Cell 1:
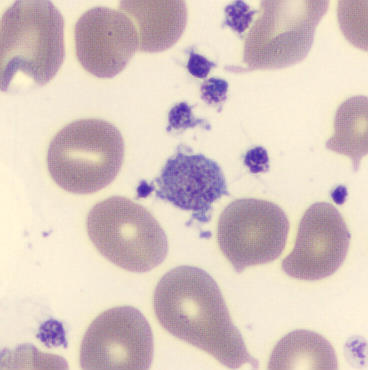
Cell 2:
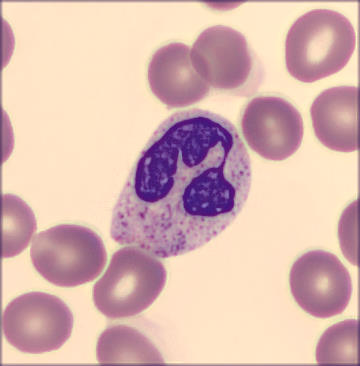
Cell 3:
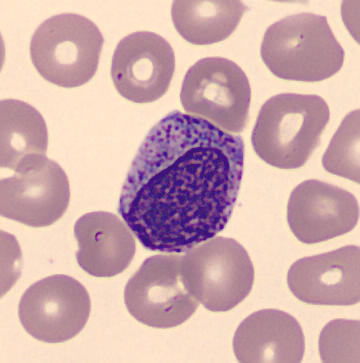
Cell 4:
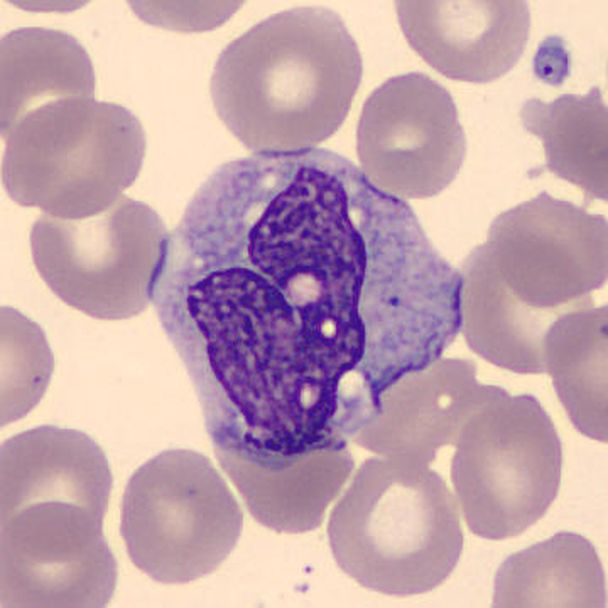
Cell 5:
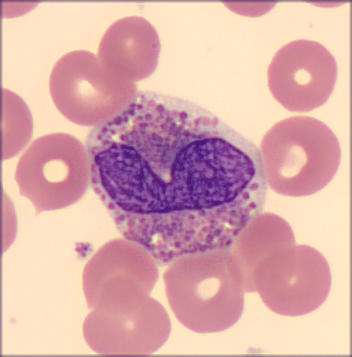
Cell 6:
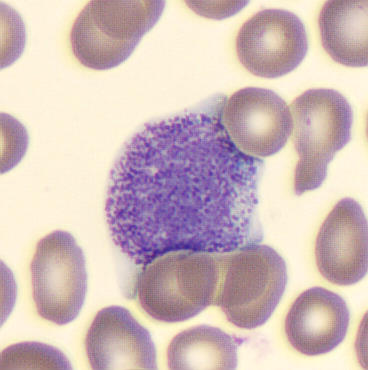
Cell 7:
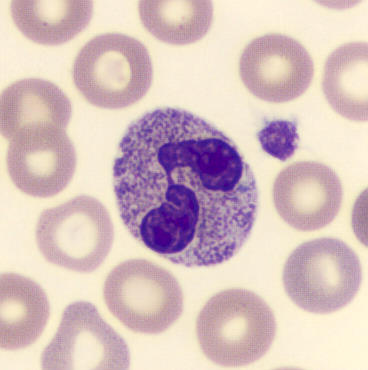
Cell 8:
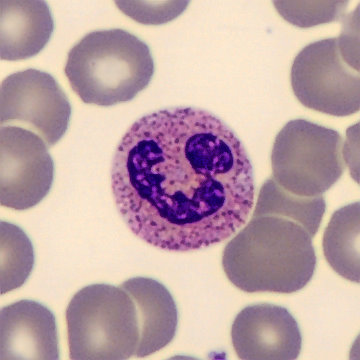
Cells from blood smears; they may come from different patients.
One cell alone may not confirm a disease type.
Cell 1: giant platelet
Cell 2: neutrophil
Cell 3: myelocyte
Cell 4: monocyte
Cell 5: eosinophil
Cell 6: promyelocyte
Cell 7: neutrophil
Cell 8: neutrophil